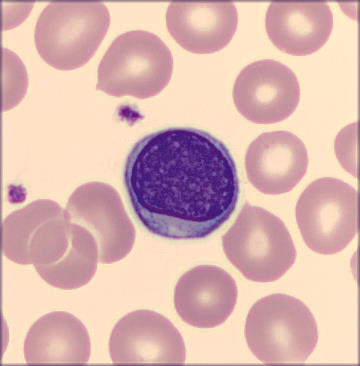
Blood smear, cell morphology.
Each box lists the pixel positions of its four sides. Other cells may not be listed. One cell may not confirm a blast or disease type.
Lymphocyte: left=123, top=124, right=240, bottom=240